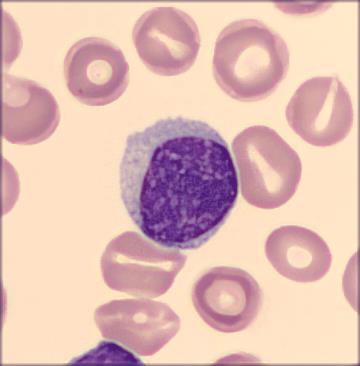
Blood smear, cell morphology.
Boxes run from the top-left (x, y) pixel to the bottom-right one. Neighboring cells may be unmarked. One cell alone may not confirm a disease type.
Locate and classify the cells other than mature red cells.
Chronic lymphocytic leukemia cell: (118, 116) to (240, 251)